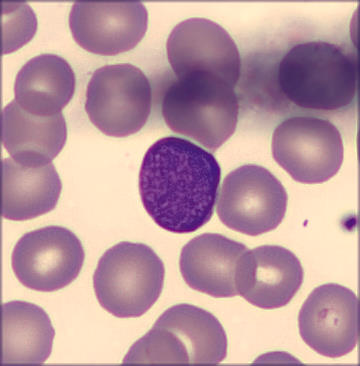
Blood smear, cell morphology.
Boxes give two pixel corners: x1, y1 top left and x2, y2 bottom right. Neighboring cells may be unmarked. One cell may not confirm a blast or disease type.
Follicular lymphoma cell: x1=136 y1=134 x2=220 y2=233